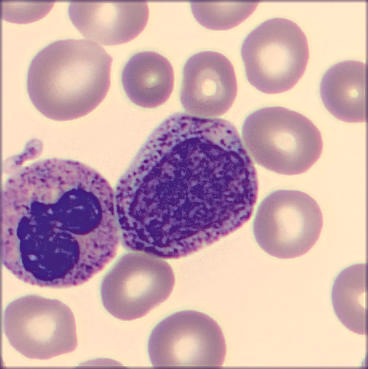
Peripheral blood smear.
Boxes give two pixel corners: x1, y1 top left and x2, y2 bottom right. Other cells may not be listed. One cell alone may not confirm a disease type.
Neutrophil: x1=0 y1=135 x2=115 y2=292
Myelocyte: x1=113 y1=113 x2=260 y2=261